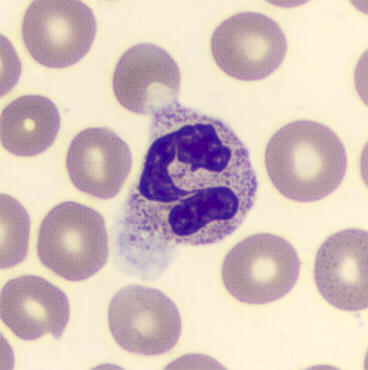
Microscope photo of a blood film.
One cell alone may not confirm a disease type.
Neutrophil.